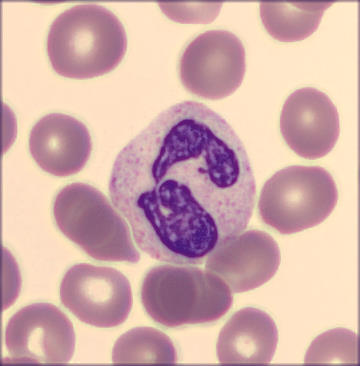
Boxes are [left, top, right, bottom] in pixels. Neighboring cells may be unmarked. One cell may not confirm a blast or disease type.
Peripheral blood smear.
[109, 100, 256, 265]: neutrophil